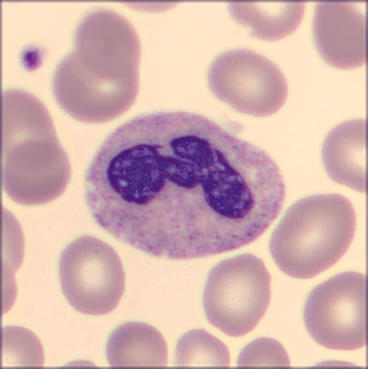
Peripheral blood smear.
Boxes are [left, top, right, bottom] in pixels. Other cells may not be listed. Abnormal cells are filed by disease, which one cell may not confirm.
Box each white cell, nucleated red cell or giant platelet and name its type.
Neutrophil: [83, 106, 281, 262]